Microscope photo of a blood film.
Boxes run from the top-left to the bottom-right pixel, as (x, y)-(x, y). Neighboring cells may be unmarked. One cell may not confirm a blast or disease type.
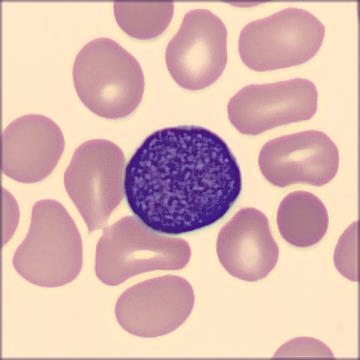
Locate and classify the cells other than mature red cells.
Undifferentiated blast: (122, 121)-(243, 235)